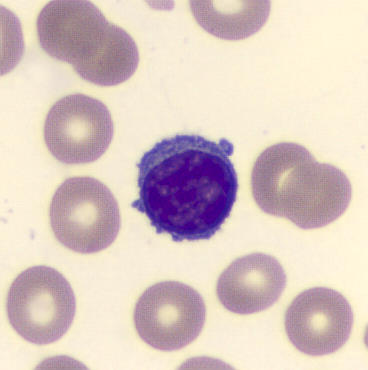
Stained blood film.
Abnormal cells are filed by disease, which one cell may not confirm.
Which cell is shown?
The cell is a lymphocyte.